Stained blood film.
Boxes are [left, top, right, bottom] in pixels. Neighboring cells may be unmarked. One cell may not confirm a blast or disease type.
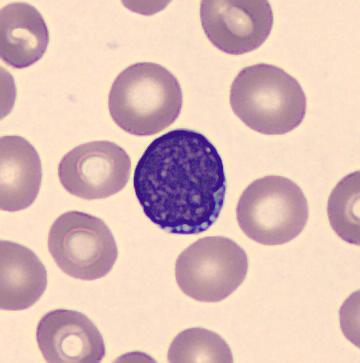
[132, 126, 227, 236]: lymphocyte